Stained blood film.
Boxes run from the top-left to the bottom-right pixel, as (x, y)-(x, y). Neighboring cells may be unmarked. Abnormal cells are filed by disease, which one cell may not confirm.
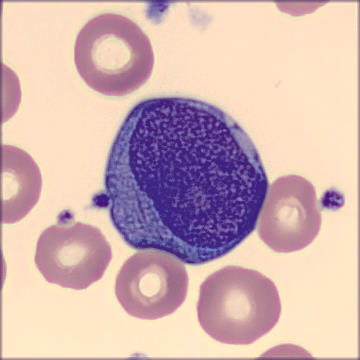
Myeloblast: (101, 93)-(270, 267)